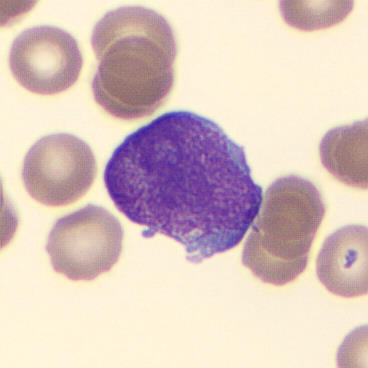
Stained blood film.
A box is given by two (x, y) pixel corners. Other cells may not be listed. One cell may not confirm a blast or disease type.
Acute promyelocytic leukemia (AML-M3) cell: (100, 106)-(263, 266)